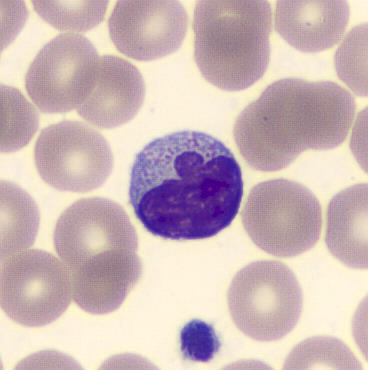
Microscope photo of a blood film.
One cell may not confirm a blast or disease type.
Large granular lymphocyte.